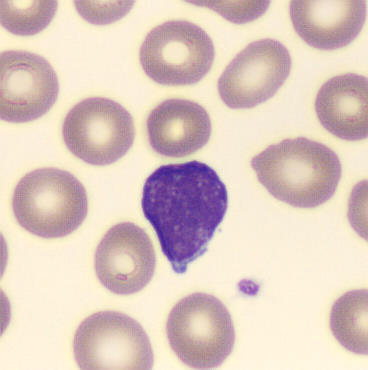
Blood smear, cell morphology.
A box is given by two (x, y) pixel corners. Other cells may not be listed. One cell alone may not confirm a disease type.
Lymphoblast: (138, 157)-(232, 274)